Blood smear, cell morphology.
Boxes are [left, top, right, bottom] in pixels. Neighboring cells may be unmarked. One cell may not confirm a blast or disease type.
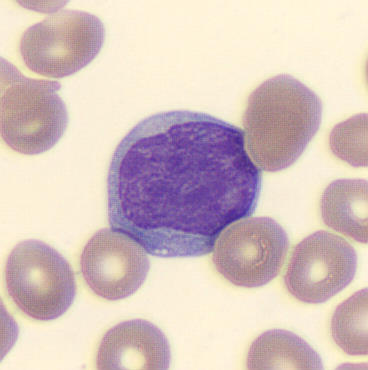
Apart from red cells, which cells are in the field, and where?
Myeloblast: [103, 104, 263, 259]